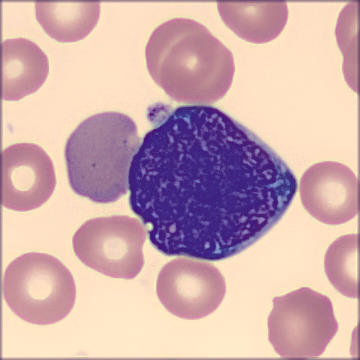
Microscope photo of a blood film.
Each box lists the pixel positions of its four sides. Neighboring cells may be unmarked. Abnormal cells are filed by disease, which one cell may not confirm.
Undifferentiated blast: left=127, top=101, right=297, bottom=263